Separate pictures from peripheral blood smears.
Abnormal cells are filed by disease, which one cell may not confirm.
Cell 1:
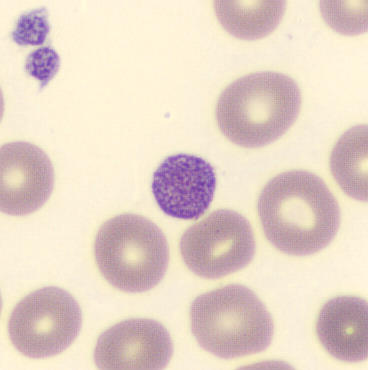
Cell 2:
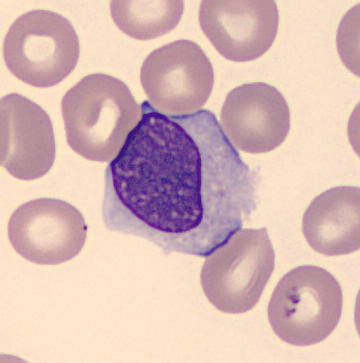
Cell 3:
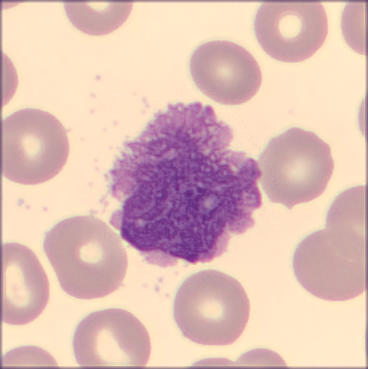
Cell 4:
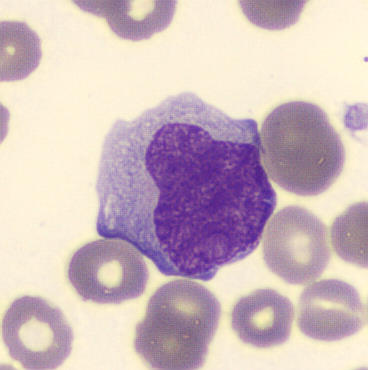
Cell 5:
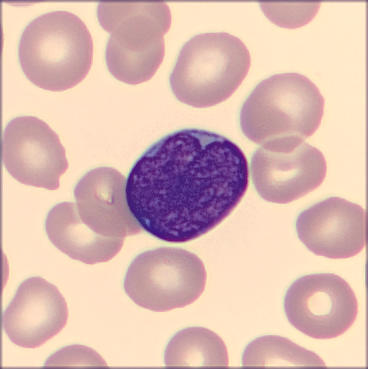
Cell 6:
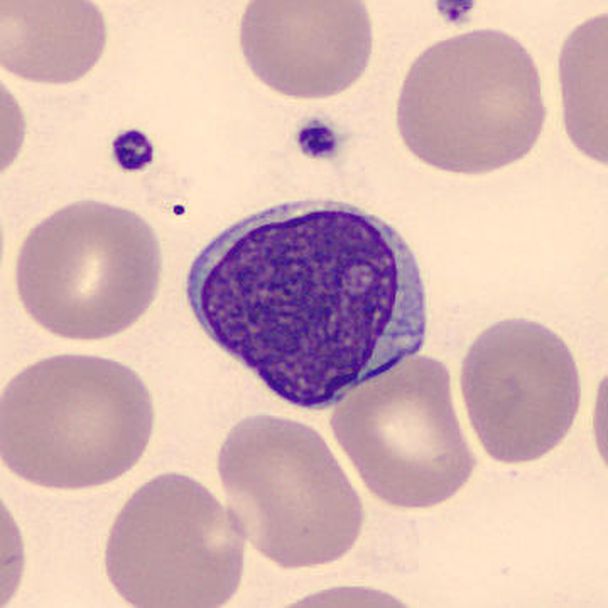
Cell 1: giant platelet
Cell 2: hyperbasophilic/activated lymphocyte
Cell 3: lysed cell
Cell 4: monoblast
Cell 5: lymphoblast
Cell 6: marginal zone lymphoma cell